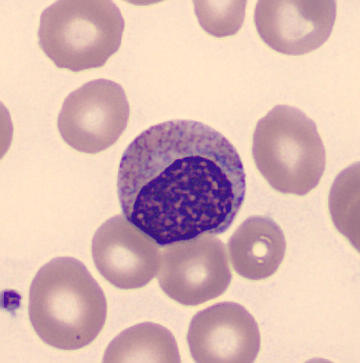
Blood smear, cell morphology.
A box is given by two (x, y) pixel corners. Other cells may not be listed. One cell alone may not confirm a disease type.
(115, 117)-(248, 247): myelocyte